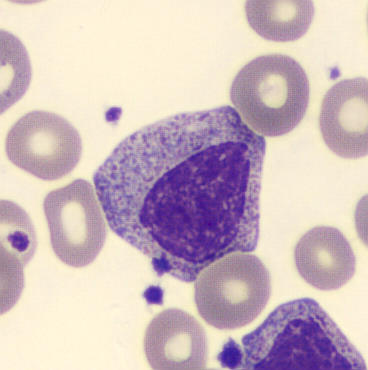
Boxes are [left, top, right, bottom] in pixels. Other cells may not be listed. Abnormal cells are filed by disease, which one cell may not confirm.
Microscope photo of a blood film.
Myelocyte: [91, 105, 268, 283]